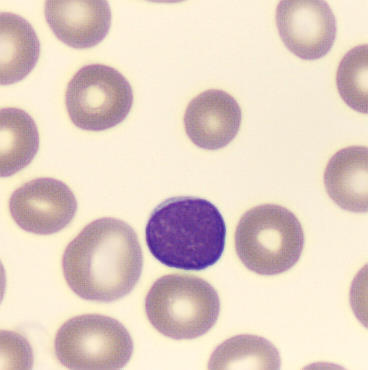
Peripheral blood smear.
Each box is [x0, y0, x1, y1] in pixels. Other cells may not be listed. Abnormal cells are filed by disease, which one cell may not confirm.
[141, 192, 228, 272]: follicular lymphoma cell